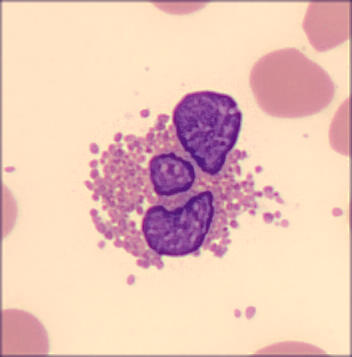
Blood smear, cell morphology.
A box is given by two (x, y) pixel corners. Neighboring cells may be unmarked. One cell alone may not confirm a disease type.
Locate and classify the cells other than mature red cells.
Eosinophil: (85, 110)-(247, 272)
Eosinophil: (168, 89)-(244, 169)